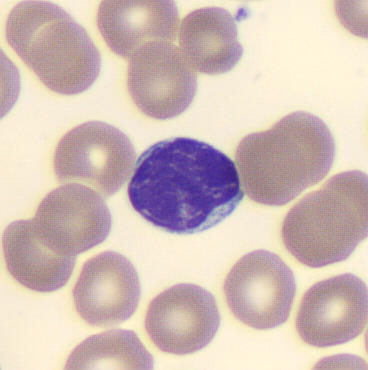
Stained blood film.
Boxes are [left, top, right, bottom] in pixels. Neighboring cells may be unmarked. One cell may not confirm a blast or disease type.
Chronic lymphocytic leukemia cell: [125, 133, 245, 237]